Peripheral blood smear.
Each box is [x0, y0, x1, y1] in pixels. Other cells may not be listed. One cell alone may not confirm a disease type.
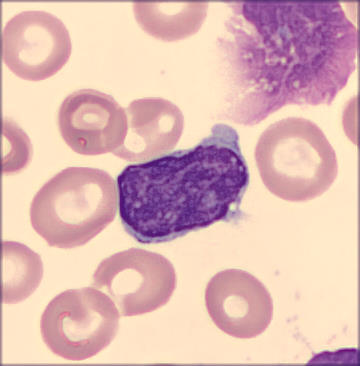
Chronic lymphocytic leukemia cell: [116, 123, 251, 246]
Chronic lymphocytic leukemia cell: [286, 345, 359, 366]